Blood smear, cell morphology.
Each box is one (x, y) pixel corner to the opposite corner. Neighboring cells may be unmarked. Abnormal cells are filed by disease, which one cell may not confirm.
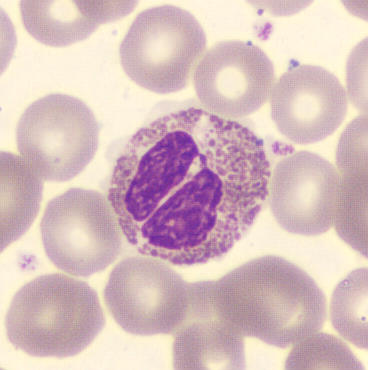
Eosinophil: (105, 103) to (271, 268)